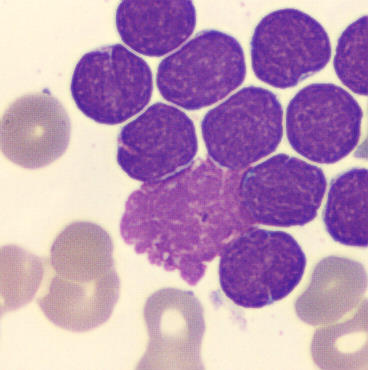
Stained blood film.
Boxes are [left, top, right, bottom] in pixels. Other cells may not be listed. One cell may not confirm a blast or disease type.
[53, 37, 150, 122]: follicular lymphoma cell
[94, 100, 196, 156]: follicular lymphoma cell
[156, 28, 244, 109]: follicular lymphoma cell
[196, 83, 261, 156]: follicular lymphoma cell
[214, 238, 316, 308]: follicular lymphoma cell
[232, 3, 329, 80]: follicular lymphoma cell
[236, 153, 327, 228]: follicular lymphoma cell
[271, 71, 356, 168]: follicular lymphoma cell
8 cells are marked: follicular lymphoma cell (8).